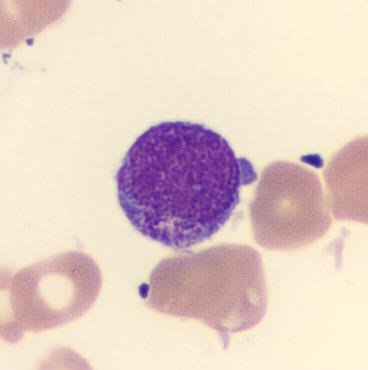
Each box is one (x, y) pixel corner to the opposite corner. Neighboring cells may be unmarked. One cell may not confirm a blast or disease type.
Peripheral blood smear.
(112, 118) to (242, 251): acute promyelocytic leukemia (AML-M3) cell